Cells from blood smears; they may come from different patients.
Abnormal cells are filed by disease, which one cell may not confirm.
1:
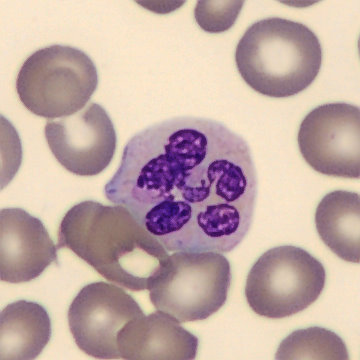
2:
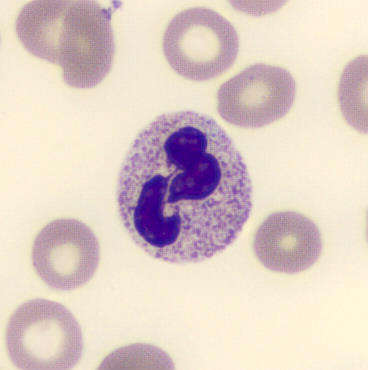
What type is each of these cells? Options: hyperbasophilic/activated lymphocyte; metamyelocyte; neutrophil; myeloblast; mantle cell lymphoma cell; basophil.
1: neutrophil
2: neutrophil